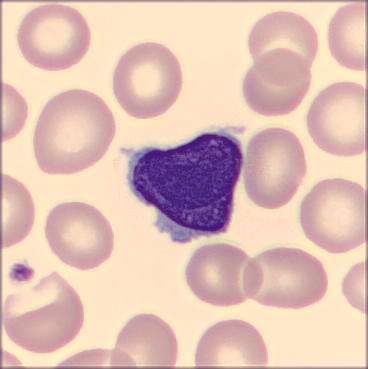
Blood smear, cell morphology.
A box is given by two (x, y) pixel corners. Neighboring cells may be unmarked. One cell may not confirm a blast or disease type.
(126, 128)-(243, 243): Sézary cell